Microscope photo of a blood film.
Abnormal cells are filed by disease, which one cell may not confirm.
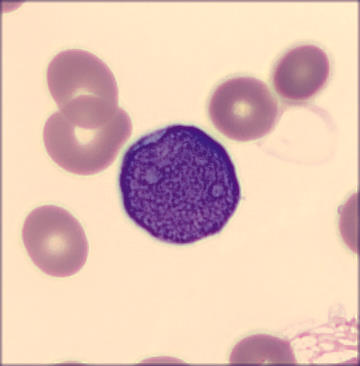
Lymphoblast.